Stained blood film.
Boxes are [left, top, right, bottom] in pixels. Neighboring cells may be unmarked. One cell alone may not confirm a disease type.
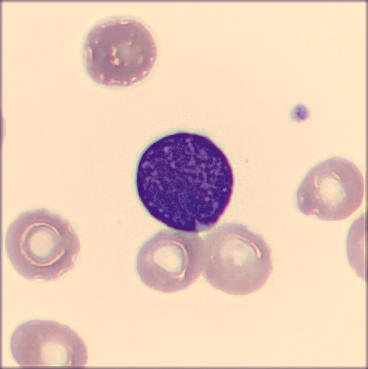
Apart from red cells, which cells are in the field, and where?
Lymphoblast: [133, 127, 235, 234]